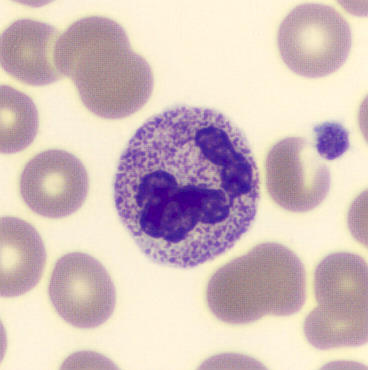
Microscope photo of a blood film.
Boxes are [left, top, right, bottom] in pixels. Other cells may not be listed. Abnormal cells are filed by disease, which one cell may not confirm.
[110, 103, 262, 271]: neutrophil